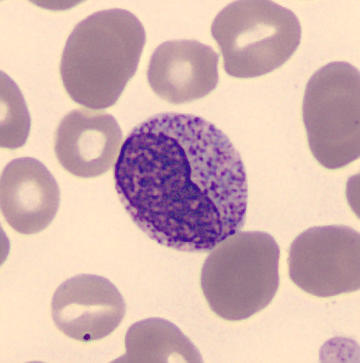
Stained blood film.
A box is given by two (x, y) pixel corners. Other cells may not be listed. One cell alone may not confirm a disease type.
Metamyelocyte: (111, 111)-(250, 255)